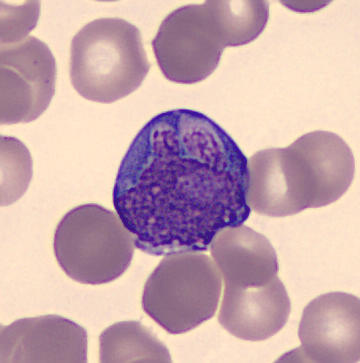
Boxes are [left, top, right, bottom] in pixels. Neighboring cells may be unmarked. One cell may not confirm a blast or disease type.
Stained blood film.
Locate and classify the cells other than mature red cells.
Lymphoblast: [111, 106, 251, 255]